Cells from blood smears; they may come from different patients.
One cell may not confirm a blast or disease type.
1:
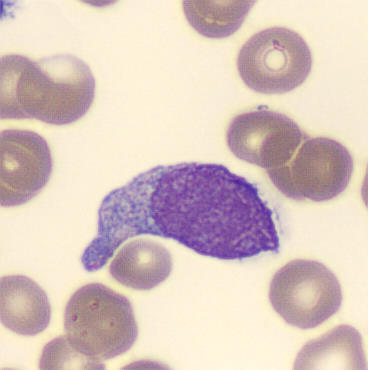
Undifferentiated blast.
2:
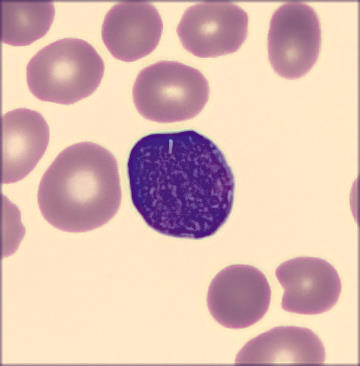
Follicular lymphoma cell.